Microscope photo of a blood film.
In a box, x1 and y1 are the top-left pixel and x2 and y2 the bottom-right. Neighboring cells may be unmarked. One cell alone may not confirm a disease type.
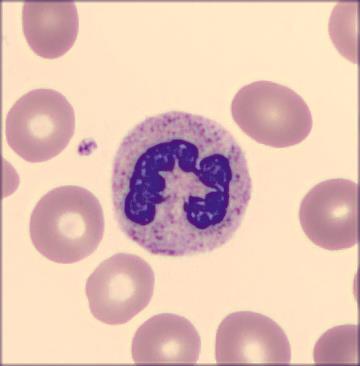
Neutrophil: x1=110 y1=109 x2=252 y2=259